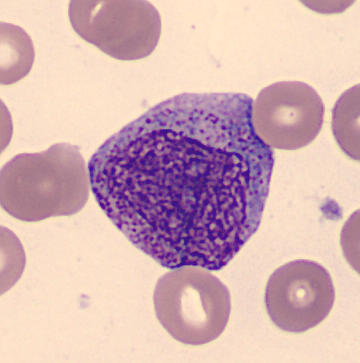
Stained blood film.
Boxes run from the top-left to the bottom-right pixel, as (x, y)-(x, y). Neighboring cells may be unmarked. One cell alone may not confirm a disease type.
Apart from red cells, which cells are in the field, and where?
Promyelocyte: (85, 88)-(277, 275)